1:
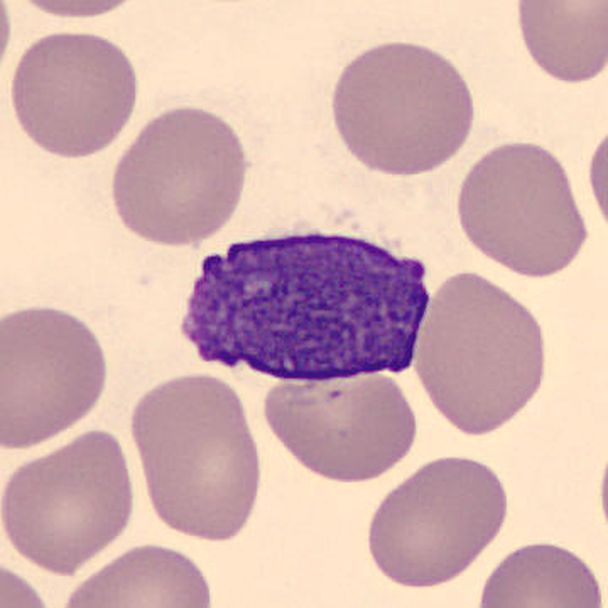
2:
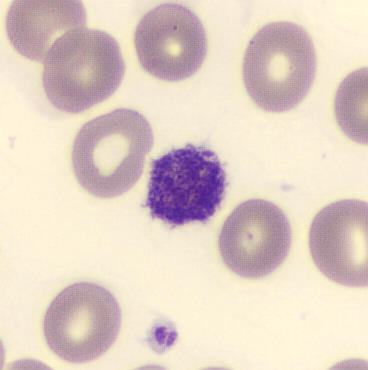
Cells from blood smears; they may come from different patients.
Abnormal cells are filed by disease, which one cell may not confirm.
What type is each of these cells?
1: lysed cell
2: giant platelet